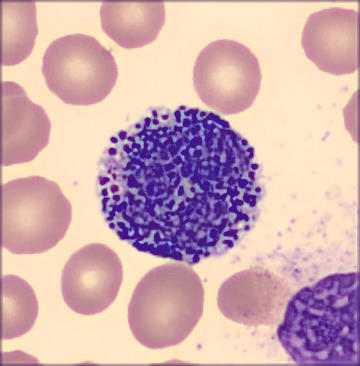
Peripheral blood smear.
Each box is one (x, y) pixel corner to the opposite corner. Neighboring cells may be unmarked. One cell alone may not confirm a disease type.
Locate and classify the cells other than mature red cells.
Basophil: (94, 103) to (263, 266)